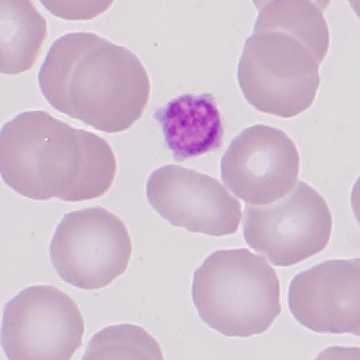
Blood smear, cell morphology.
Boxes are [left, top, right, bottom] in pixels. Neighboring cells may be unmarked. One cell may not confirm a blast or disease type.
[155, 90, 225, 159]: giant platelet